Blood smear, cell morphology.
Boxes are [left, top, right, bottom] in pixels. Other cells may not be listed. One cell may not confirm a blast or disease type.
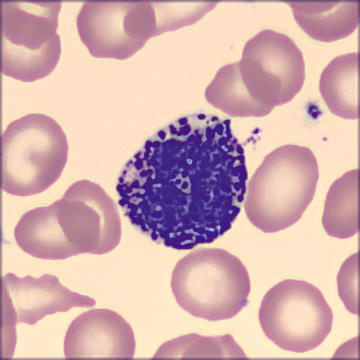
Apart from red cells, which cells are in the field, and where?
Basophil: [115, 111, 251, 253]